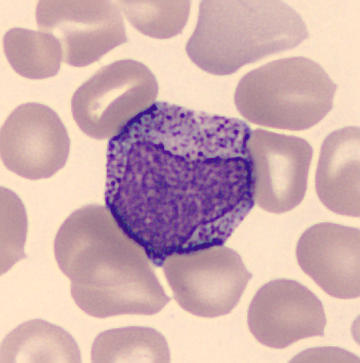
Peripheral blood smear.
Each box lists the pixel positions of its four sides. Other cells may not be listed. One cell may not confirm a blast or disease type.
Promyelocyte: left=102, top=99, right=259, bottom=266